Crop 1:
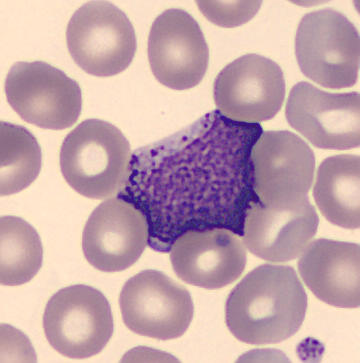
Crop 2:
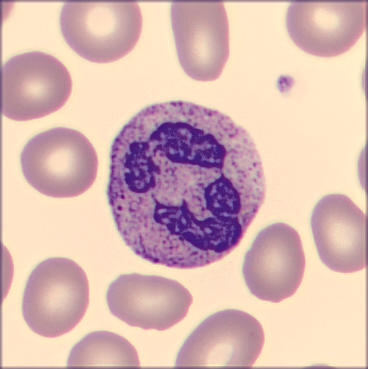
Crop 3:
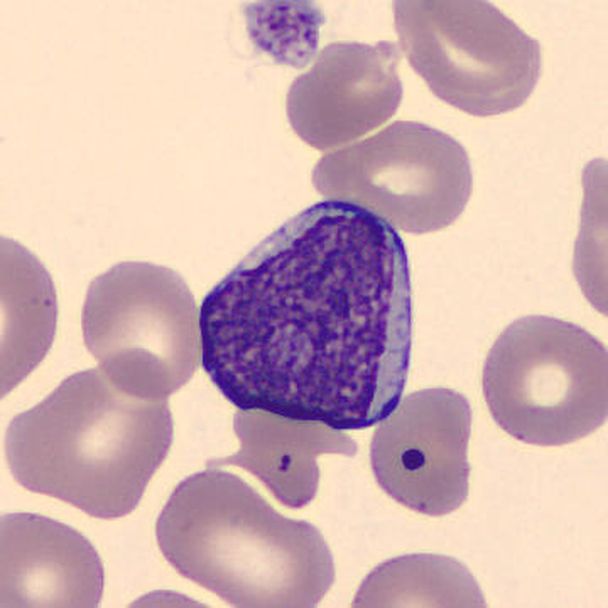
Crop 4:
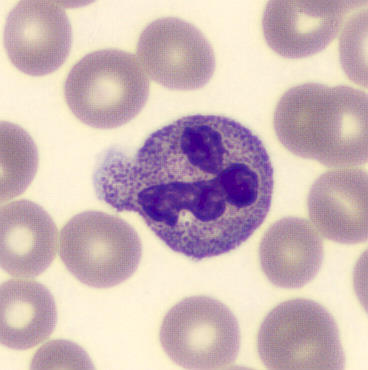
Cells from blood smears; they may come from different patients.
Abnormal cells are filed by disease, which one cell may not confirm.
Crop 1: large granular lymphocyte
Crop 2: neutrophil
Crop 3: myeloblast
Crop 4: neutrophil